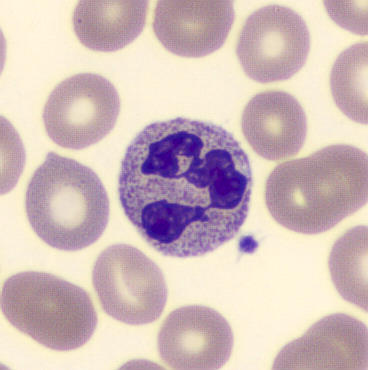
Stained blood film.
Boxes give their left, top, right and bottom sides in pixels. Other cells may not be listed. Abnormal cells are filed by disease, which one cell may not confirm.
Neutrophil: left=115, top=114, right=257, bottom=261